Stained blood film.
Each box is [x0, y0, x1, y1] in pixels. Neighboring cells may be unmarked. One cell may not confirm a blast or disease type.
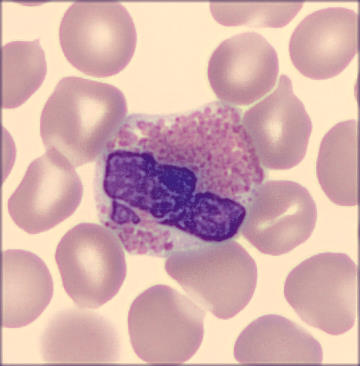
Eosinophil: [93, 100, 262, 259]